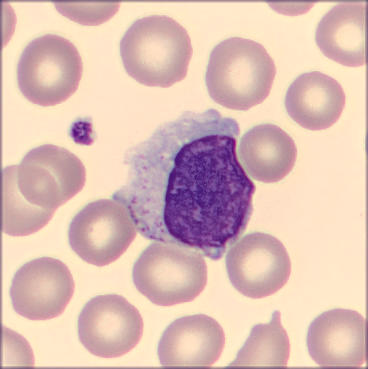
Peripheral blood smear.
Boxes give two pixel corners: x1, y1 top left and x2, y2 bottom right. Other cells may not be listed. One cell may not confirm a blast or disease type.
Large granular lymphocyte: x1=122 y1=107 x2=256 y2=260